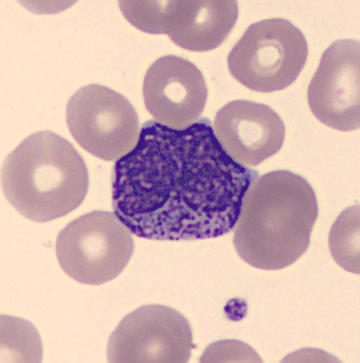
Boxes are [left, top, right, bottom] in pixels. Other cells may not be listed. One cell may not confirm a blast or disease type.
Peripheral blood smear.
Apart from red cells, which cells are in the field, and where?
Metamyelocyte: [109, 116, 253, 243]